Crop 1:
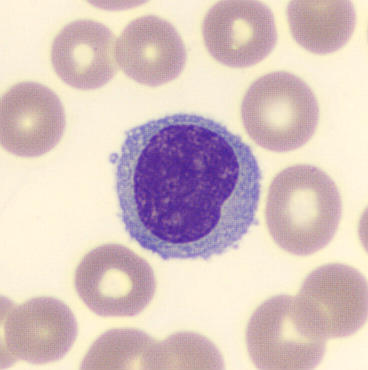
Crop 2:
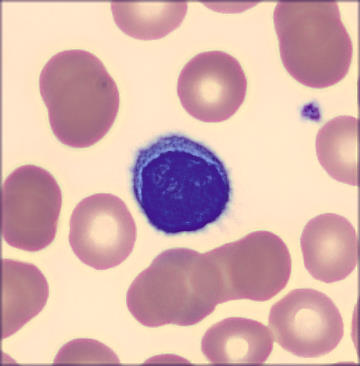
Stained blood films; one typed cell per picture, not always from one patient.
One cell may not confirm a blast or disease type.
Crop 1: marginal zone lymphoma cell
Crop 2: lymphocyte